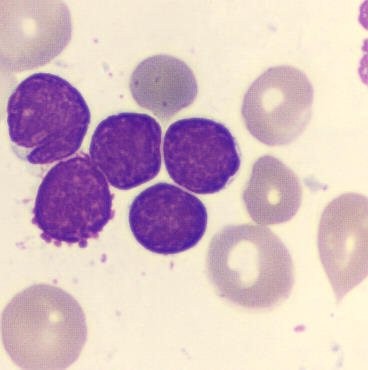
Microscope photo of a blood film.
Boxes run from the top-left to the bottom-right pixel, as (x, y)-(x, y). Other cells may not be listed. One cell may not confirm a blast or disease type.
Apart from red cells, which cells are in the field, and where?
5 cells are marked: follicular lymphoma cell (4) and lysed cell (1).
Follicular lymphoma cell: (4, 71)-(92, 166)
Lysed cell: (31, 152)-(114, 247)
Follicular lymphoma cell: (89, 109)-(162, 191)
Follicular lymphoma cell: (129, 181)-(221, 244)
Follicular lymphoma cell: (161, 116)-(241, 194)